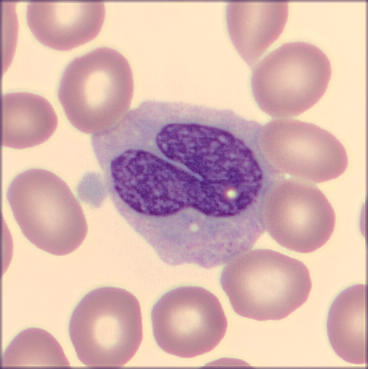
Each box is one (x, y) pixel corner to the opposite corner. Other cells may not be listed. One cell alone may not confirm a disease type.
Stained blood film.
Monocyte: (92, 97) to (271, 271)